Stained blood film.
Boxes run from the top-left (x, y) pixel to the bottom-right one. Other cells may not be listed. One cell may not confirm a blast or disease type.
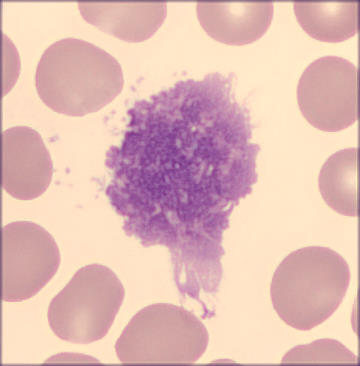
Lysed cell: (102, 75) to (259, 258)